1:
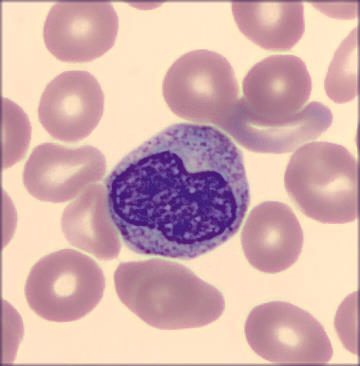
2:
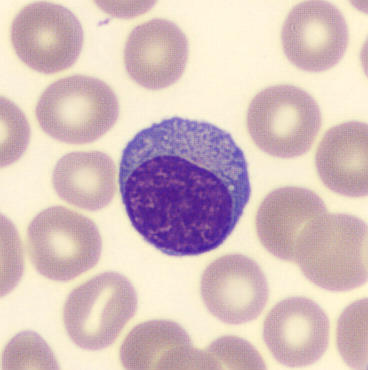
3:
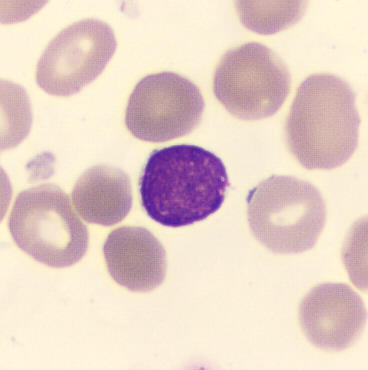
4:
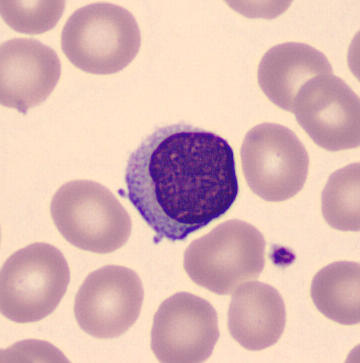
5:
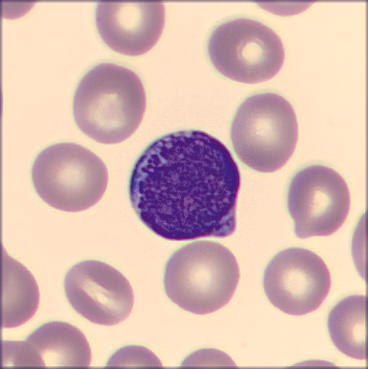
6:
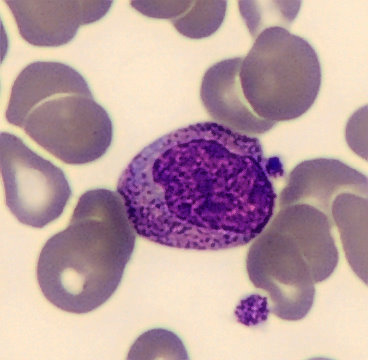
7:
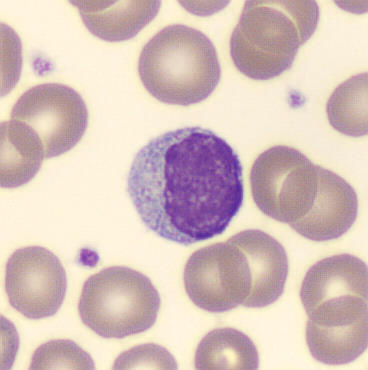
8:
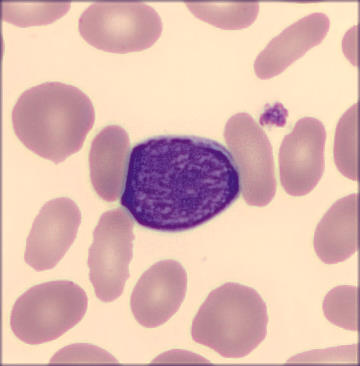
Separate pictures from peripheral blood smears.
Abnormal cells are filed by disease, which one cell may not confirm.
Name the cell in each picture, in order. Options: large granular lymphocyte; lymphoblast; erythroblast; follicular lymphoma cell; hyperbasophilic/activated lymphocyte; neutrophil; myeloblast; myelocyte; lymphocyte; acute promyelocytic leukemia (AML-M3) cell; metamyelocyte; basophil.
1: metamyelocyte
2: hyperbasophilic/activated lymphocyte
3: follicular lymphoma cell
4: lymphocyte
5: lymphoblast
6: myelocyte
7: large granular lymphocyte
8: lymphoblast